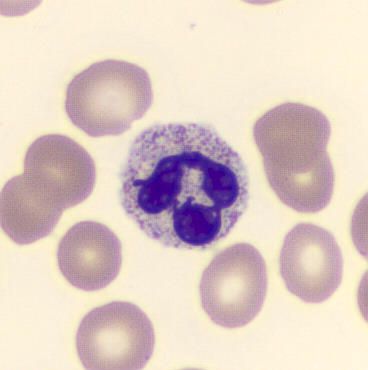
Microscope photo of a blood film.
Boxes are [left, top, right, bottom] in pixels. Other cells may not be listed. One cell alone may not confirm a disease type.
Neutrophil: [117, 119, 253, 252]